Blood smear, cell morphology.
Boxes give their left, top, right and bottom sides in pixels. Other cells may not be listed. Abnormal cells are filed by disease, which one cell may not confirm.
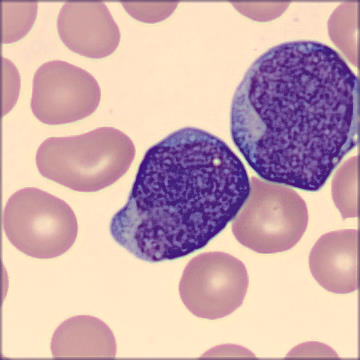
Undifferentiated blast: left=111, top=123, right=252, bottom=263
Undifferentiated blast: left=229, top=41, right=357, bottom=192